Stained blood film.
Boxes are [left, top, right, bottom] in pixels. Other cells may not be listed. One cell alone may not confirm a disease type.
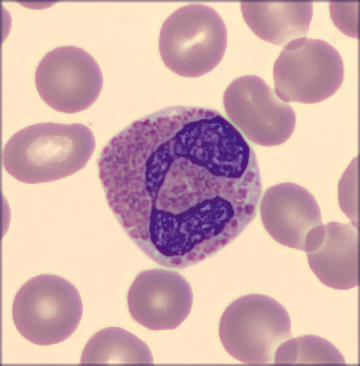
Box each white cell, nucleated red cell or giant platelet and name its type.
Eosinophil: [96, 103, 261, 269]